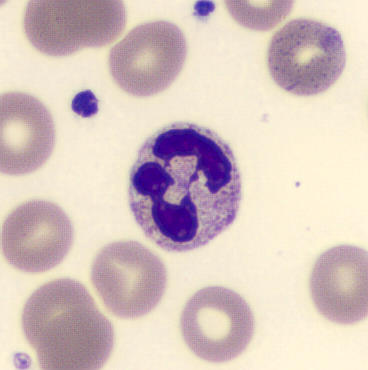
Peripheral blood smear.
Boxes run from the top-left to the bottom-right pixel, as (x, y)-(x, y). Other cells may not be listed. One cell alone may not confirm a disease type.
Neutrophil: (126, 119)-(244, 254)